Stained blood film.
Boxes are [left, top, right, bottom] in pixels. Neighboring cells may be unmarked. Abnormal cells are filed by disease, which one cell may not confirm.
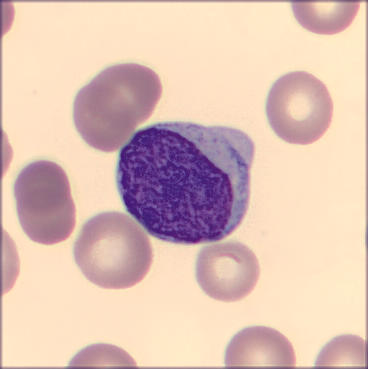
[113, 118, 254, 247]: lymphocyte